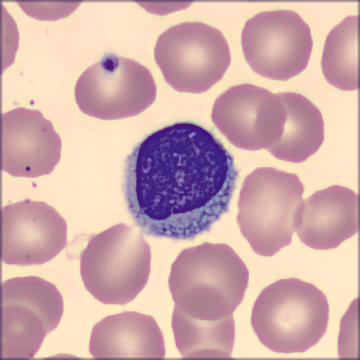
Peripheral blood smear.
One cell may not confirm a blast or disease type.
Cell type: large granular lymphocyte.